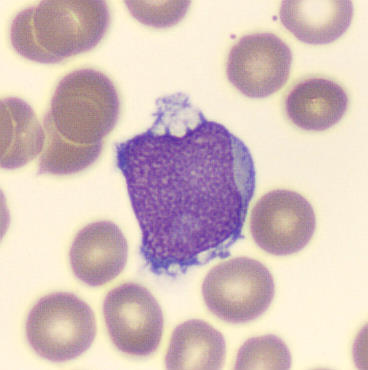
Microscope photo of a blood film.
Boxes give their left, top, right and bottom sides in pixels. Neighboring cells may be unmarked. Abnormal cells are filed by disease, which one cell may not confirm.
left=112, top=95, right=259, bottom=280: undifferentiated blast